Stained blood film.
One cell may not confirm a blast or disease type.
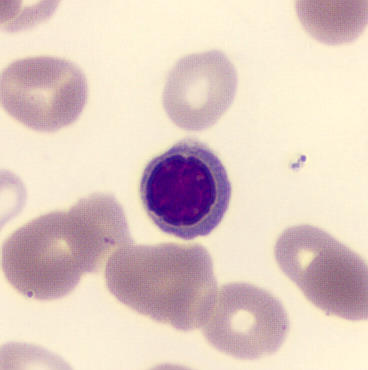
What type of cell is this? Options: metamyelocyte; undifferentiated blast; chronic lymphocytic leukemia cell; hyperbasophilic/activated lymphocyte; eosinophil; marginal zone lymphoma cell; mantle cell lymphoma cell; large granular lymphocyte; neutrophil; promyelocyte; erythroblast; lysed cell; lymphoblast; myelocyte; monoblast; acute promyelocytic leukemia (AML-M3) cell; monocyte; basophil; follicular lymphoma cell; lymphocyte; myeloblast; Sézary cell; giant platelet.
This is an erythroblast.